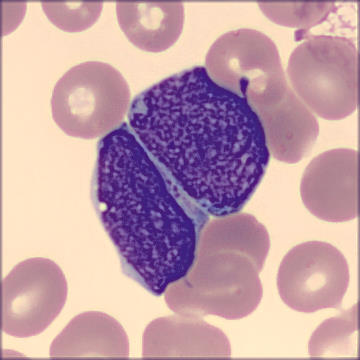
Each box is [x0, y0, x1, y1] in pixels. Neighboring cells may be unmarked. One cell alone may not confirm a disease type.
Blood smear, cell morphology.
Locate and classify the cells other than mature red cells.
Undifferentiated blast: [72, 119, 193, 294]
Undifferentiated blast: [129, 74, 269, 197]